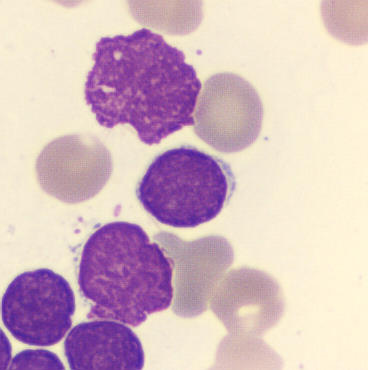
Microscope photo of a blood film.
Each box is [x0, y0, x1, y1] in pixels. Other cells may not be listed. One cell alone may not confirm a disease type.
3 cells are marked: follicular lymphoma cell (2) and lysed cell (1).
[1, 266, 75, 347]: follicular lymphoma cell
[74, 13, 270, 139]: lysed cell
[135, 144, 234, 229]: follicular lymphoma cell